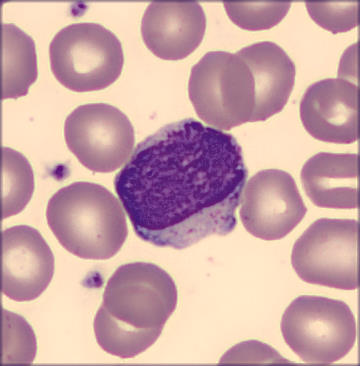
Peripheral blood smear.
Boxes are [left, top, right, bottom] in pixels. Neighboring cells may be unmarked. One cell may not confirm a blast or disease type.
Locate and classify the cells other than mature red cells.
Large granular lymphocyte: [114, 117, 249, 250]